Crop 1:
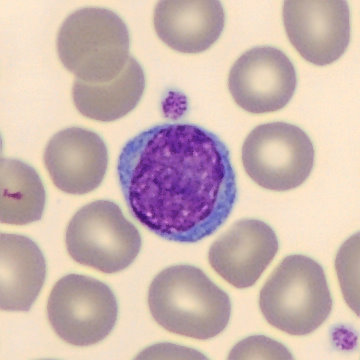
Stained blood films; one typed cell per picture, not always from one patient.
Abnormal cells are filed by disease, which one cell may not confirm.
Lymphocyte.
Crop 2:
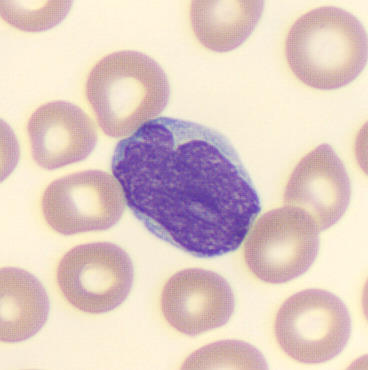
Lymphoblast.